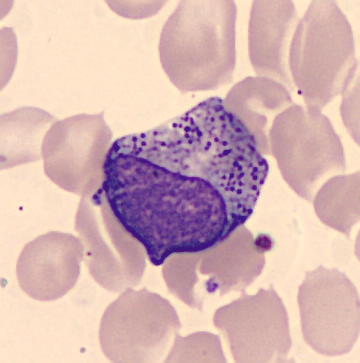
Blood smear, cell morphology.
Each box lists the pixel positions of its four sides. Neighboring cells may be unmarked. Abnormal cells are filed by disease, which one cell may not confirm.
Large granular lymphocyte: left=97, top=99, right=267, bottom=264